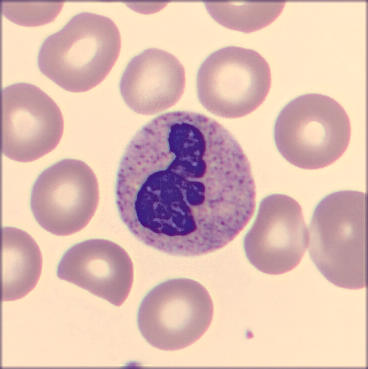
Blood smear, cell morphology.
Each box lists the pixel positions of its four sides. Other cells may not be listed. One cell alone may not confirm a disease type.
Neutrophil: left=113, top=107, right=256, bottom=258